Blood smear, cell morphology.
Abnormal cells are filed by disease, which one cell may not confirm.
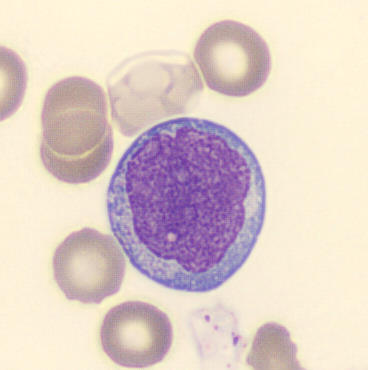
Classified as a monoblast.